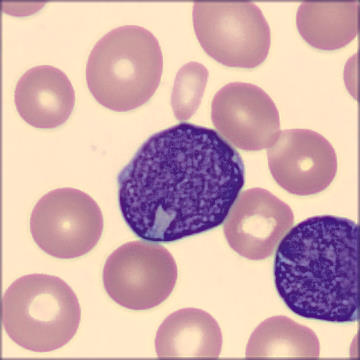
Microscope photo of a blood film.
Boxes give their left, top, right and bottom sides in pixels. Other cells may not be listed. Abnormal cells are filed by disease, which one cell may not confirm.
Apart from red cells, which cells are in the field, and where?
Undifferentiated blast: left=116, top=121, right=247, bottom=244
Undifferentiated blast: left=272, top=211, right=360, bottom=322